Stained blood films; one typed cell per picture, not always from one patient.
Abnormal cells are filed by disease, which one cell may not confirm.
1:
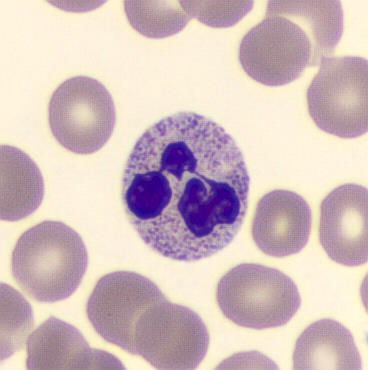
Neutrophil.
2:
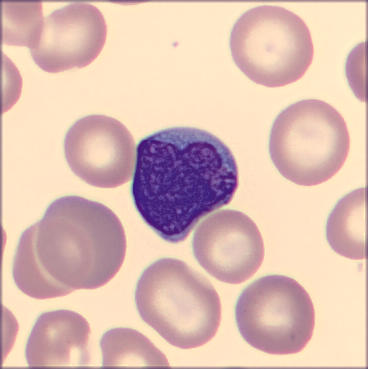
Lymphoblast.